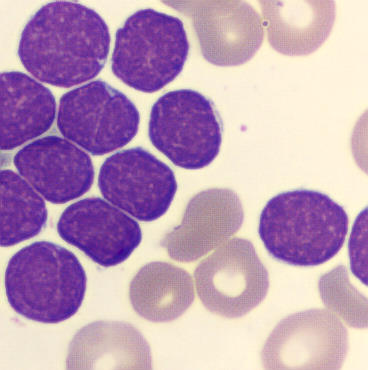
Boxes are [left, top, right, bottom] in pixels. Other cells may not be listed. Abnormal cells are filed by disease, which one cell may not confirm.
Blood smear, cell morphology.
5 cells are marked: follicular lymphoma cell (5).
[2, 234, 87, 321]: follicular lymphoma cell
[5, 136, 96, 207]: follicular lymphoma cell
[112, 5, 188, 91]: follicular lymphoma cell
[143, 79, 204, 181]: follicular lymphoma cell
[257, 188, 347, 266]: follicular lymphoma cell